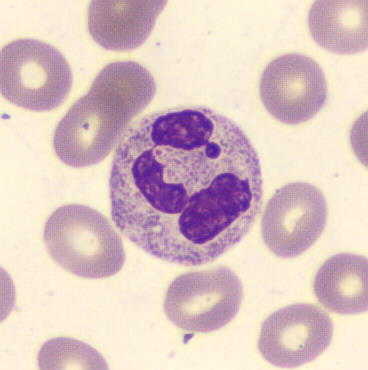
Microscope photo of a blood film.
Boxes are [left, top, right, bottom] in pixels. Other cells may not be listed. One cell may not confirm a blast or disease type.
Neutrophil: [106, 105, 265, 268]